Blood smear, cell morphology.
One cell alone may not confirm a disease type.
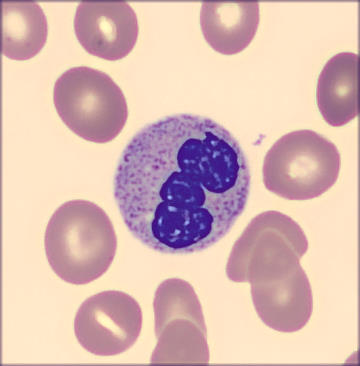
Neutrophil.